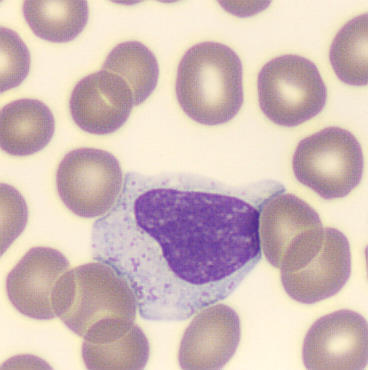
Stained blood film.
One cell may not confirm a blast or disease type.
The cell is a large granular lymphocyte.